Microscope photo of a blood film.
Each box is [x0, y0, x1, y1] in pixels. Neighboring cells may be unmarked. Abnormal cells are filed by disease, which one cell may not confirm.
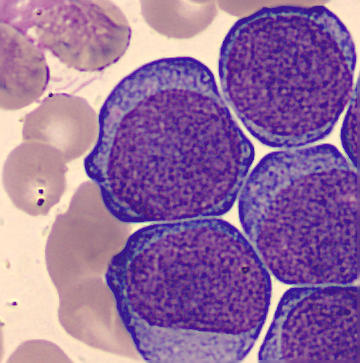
[83, 55, 252, 221]: monoblast
[106, 219, 272, 363]: monoblast
[221, 6, 356, 145]: monoblast
[240, 153, 358, 262]: monoblast
4 cells are marked: monoblast (4).